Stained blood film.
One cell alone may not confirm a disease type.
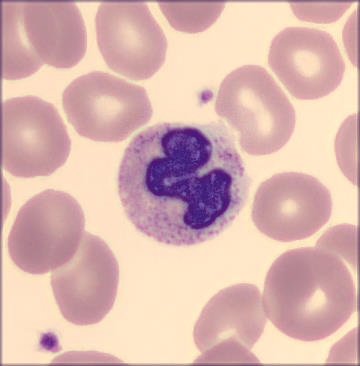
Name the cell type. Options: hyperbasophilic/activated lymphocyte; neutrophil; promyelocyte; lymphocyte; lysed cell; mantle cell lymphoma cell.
The cell is a neutrophil.